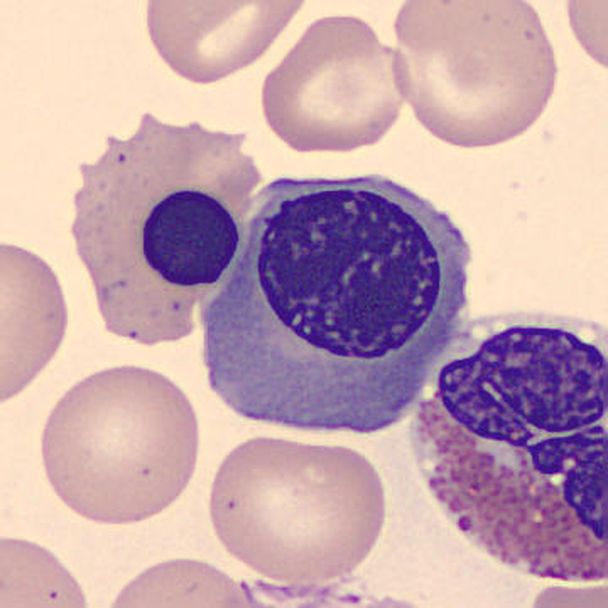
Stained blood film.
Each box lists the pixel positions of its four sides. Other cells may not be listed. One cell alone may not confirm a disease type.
Erythroblast: left=70, top=112, right=259, bottom=346
Erythroblast: left=201, top=172, right=471, bottom=437
Eosinophil: left=408, top=312, right=608, bottom=587
3 cells are marked: erythroblast (2) and eosinophil (1).